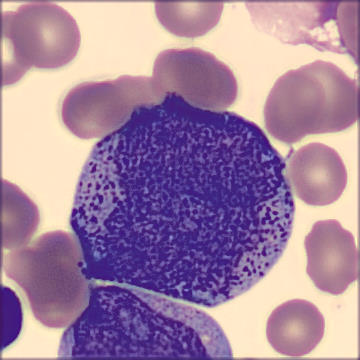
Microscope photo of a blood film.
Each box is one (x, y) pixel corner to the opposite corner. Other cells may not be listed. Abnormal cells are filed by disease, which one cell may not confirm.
(72, 92) to (294, 309): acute promyelocytic leukemia (AML-M3) cell